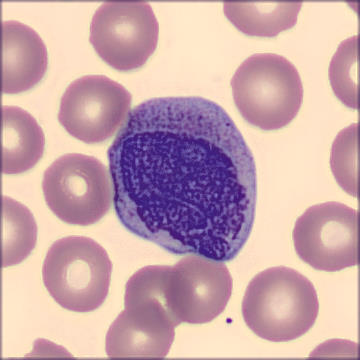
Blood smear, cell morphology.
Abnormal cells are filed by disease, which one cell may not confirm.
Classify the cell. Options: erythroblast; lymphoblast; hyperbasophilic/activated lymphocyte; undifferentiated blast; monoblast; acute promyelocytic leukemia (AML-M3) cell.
Acute promyelocytic leukemia (AML-M3) cell.